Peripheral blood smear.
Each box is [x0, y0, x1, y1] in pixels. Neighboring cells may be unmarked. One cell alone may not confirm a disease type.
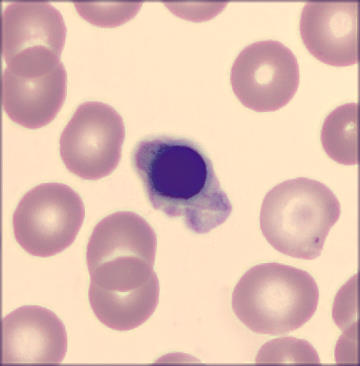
[132, 132, 231, 234]: erythroblast